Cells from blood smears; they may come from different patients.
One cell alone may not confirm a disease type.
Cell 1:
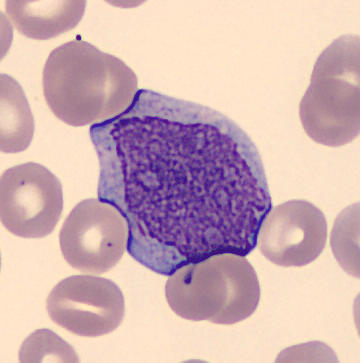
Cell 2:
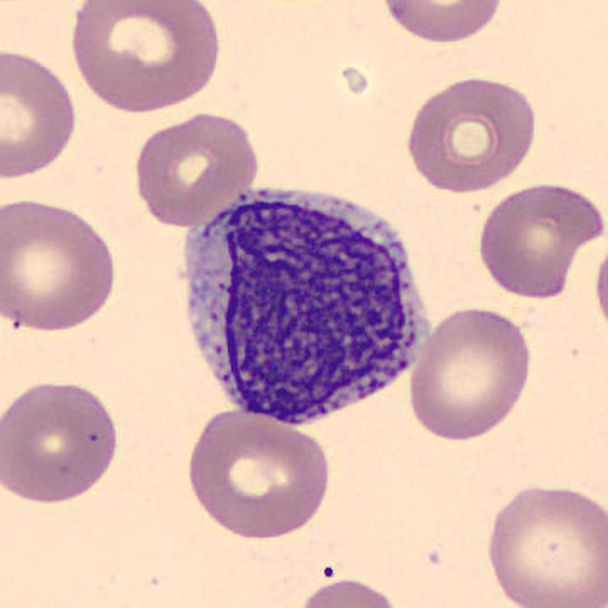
Cell 1: myeloblast
Cell 2: myelocyte